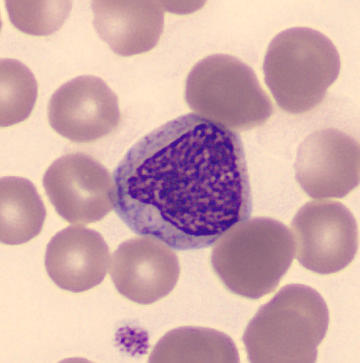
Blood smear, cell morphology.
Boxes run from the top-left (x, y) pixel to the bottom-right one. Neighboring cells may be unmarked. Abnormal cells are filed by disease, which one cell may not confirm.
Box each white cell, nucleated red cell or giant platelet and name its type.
Myelocyte: (112, 113) to (253, 252)